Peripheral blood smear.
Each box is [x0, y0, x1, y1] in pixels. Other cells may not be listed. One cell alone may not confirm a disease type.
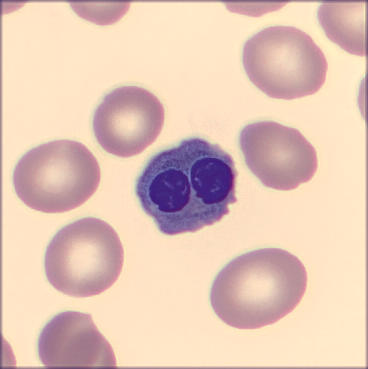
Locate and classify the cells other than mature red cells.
Erythroblast: [134, 134, 237, 237]